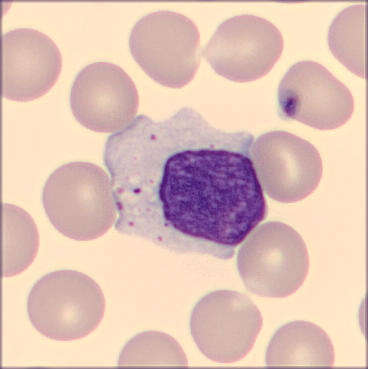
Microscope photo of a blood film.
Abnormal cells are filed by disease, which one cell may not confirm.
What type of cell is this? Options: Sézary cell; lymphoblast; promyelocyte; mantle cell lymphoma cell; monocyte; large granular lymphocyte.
The cell is a large granular lymphocyte.